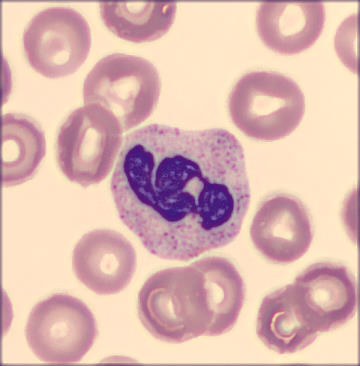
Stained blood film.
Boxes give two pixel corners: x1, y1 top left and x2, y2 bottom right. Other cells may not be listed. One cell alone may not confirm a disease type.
x1=108 y1=121 x2=251 y2=262: neutrophil